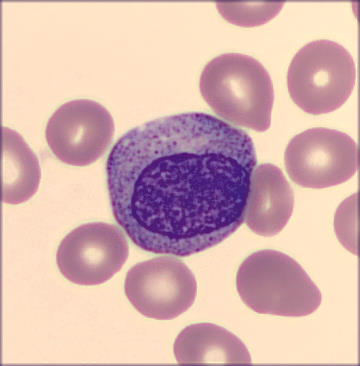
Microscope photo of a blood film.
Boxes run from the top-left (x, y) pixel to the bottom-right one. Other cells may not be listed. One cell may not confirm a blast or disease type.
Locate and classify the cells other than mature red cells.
Myelocyte: (103, 111) to (258, 258)